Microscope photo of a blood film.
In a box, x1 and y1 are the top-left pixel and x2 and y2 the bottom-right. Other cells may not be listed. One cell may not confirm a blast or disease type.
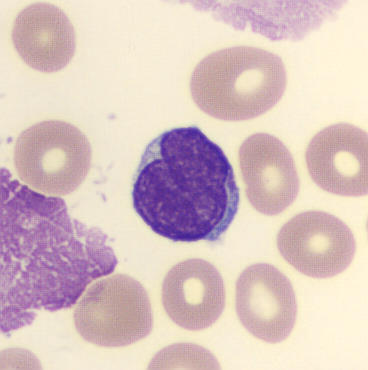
Lysed cell: x1=0 y1=166 x2=115 y2=335
Mantle cell lymphoma cell: x1=129 y1=123 x2=241 y2=245